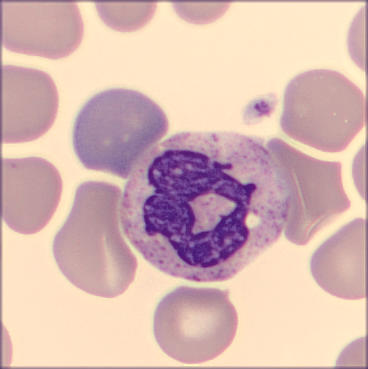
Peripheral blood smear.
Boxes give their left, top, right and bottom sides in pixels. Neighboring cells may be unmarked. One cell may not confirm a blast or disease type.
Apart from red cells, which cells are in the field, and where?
Neutrophil: left=119, top=129, right=284, bottom=284